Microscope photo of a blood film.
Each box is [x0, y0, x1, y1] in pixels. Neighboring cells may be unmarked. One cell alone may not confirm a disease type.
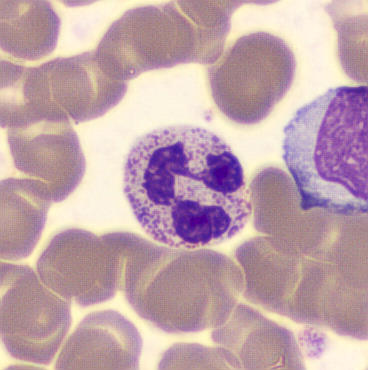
Neutrophil: [121, 121, 252, 252]